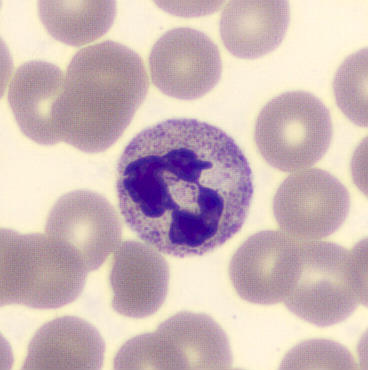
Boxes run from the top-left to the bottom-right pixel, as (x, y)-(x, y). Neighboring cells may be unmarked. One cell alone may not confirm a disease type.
Blood smear, cell morphology.
(113, 116)-(256, 261): neutrophil